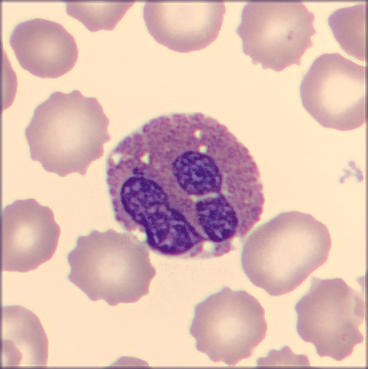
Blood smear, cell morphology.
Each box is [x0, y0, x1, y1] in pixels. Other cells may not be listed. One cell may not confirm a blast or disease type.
Eosinophil: [104, 110, 264, 262]